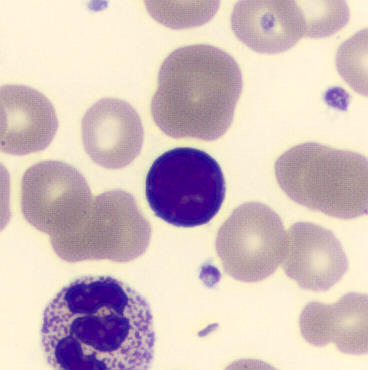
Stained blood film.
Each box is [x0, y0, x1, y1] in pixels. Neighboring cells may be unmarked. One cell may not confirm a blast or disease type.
Neutrophil: [47, 272, 170, 364]
Chronic lymphocytic leukemia cell: [141, 144, 229, 227]